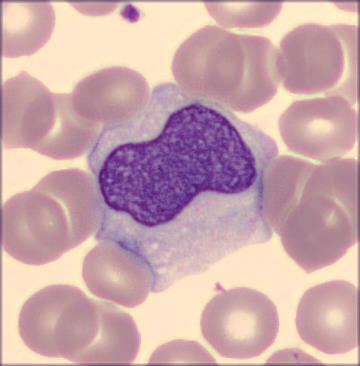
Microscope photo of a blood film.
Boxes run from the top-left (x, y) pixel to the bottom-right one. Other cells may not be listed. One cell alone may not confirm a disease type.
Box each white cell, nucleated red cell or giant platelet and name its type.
Monocyte: (88, 78) to (278, 292)